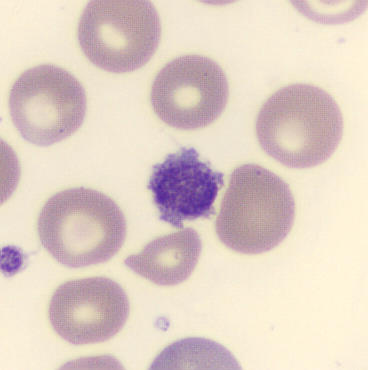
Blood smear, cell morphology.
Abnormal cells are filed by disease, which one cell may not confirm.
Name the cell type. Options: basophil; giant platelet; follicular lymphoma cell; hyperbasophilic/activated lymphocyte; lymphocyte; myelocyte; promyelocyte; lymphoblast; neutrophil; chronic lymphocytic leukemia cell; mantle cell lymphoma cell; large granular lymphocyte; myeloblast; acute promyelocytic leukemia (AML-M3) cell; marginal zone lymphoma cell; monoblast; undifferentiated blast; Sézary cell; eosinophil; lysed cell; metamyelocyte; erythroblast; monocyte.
Giant platelet.